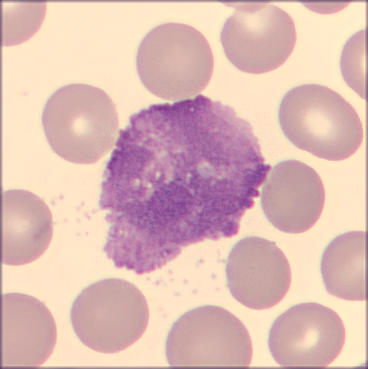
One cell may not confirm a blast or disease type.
Stained blood film.
The cell is a lysed cell.